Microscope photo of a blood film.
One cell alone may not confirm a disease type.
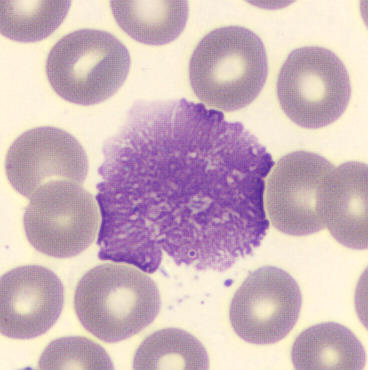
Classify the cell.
The cell is a lysed cell.